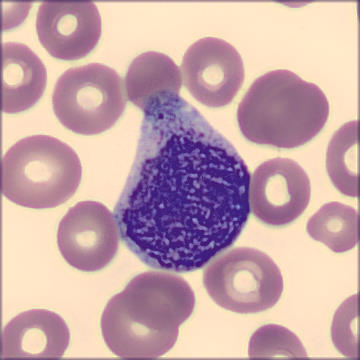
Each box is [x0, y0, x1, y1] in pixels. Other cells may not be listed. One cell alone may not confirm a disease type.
Peripheral blood smear.
[111, 91, 254, 272]: acute promyelocytic leukemia (AML-M3) cell